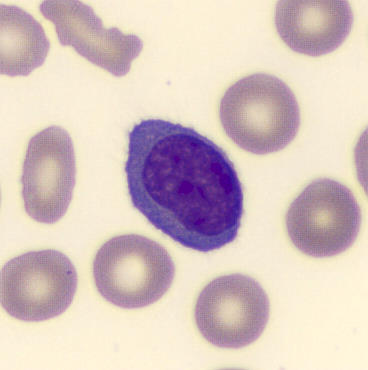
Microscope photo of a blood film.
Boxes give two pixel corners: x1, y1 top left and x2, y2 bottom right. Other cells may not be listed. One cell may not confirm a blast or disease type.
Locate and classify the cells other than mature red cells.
Lymphocyte: x1=122 y1=115 x2=248 y2=252